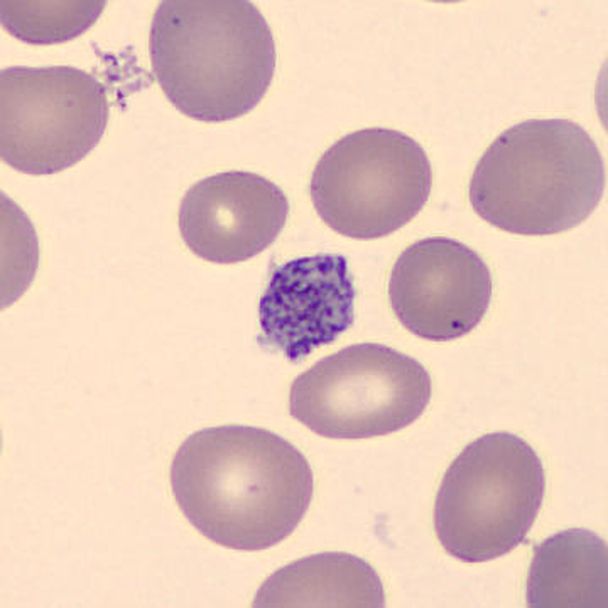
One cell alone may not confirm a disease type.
Blood smear, cell morphology.
Giant platelet.